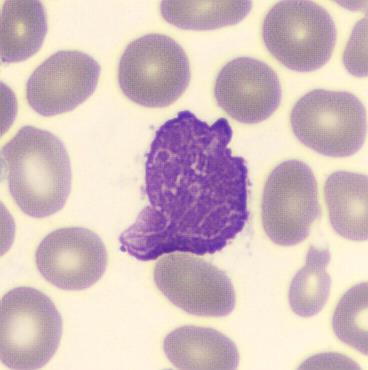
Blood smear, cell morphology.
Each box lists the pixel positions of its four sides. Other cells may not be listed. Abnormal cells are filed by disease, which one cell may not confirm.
Lysed cell: left=121, top=108, right=255, bottom=264